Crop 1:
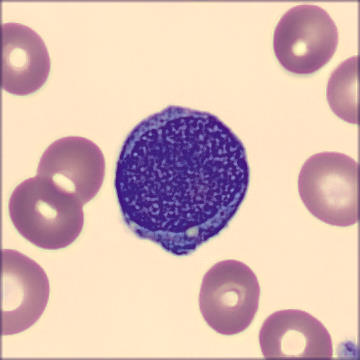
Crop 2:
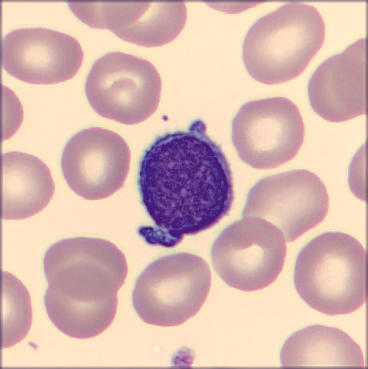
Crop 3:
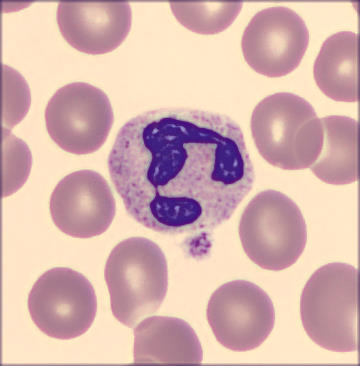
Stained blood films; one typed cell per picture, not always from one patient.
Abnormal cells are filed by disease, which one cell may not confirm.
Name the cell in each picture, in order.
Crop 1: acute promyelocytic leukemia (AML-M3) cell
Crop 2: lymphocyte
Crop 3: neutrophil